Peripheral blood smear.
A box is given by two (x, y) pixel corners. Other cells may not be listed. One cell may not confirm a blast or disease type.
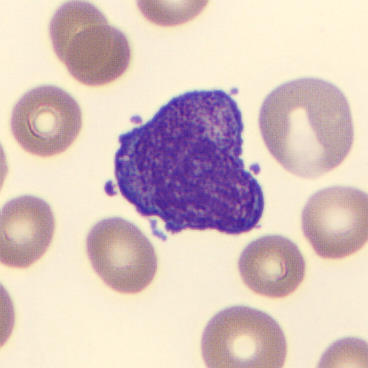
Acute promyelocytic leukemia (AML-M3) cell: (110, 89)-(267, 242)